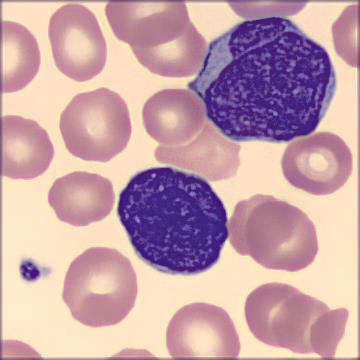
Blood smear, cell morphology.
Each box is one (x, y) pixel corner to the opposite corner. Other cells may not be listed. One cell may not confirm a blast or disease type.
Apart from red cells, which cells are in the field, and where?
Undifferentiated blast: (116, 165) to (228, 277)
Undifferentiated blast: (190, 16) to (337, 144)